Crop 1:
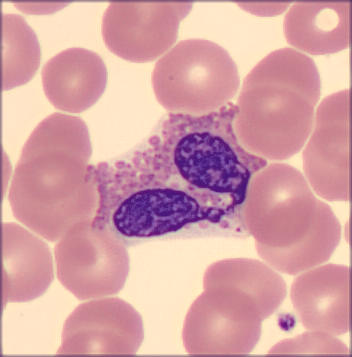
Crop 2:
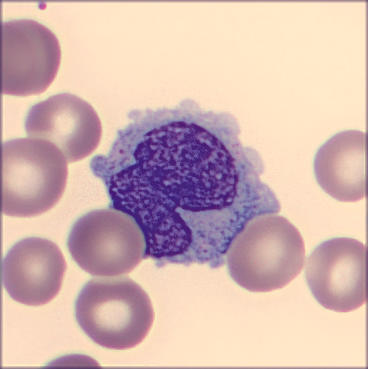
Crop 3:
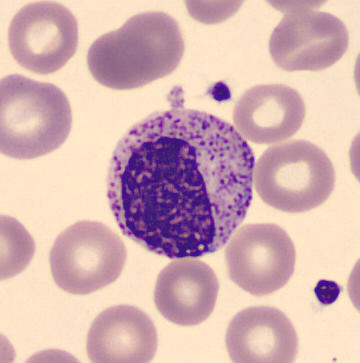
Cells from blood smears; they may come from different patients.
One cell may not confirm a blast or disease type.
Crop 1: eosinophil
Crop 2: monocyte
Crop 3: myelocyte